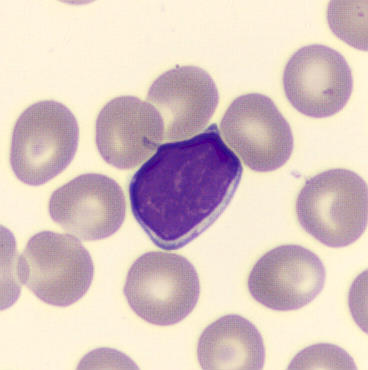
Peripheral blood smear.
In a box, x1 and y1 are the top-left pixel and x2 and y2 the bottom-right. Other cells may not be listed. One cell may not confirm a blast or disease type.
Chronic lymphocytic leukemia cell: x1=127 y1=124 x2=244 y2=251